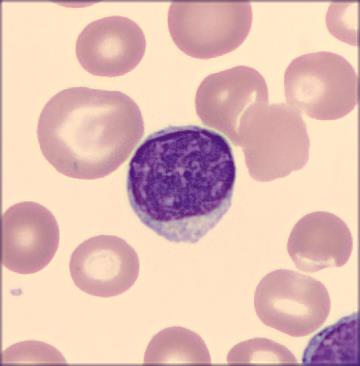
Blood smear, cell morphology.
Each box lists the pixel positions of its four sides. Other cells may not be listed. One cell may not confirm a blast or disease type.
Chronic lymphocytic leukemia cell: left=125, top=122, right=237, bottom=245